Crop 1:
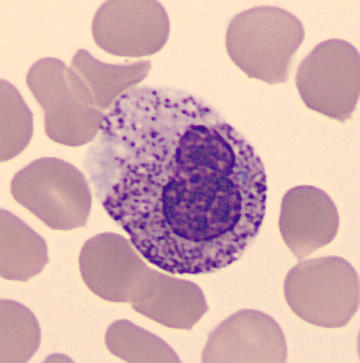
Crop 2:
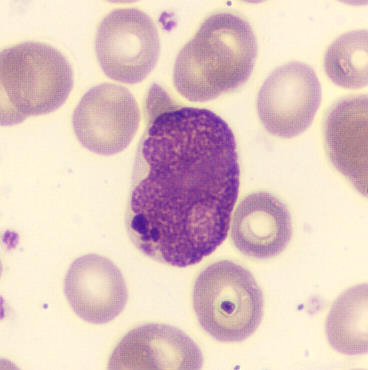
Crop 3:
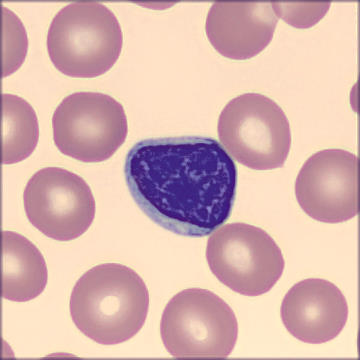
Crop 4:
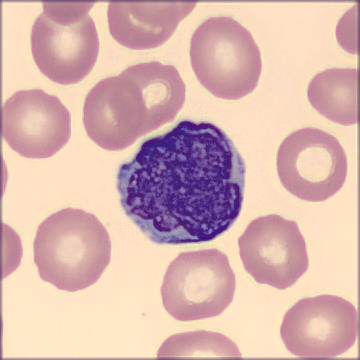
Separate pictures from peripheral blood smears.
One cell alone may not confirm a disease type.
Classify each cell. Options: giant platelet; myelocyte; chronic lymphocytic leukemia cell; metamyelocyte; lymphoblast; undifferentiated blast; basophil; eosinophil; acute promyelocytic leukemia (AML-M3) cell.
Crop 1: metamyelocyte
Crop 2: lymphoblast
Crop 3: chronic lymphocytic leukemia cell
Crop 4: undifferentiated blast